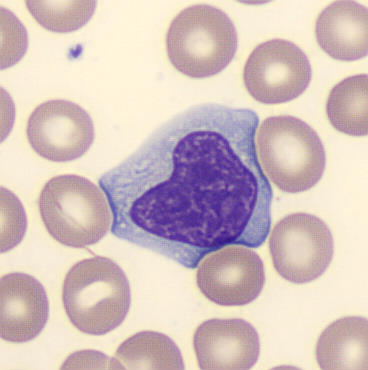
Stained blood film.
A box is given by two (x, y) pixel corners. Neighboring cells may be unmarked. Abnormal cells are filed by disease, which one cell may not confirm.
Hyperbasophilic/activated lymphocyte: (97, 101)-(277, 270)